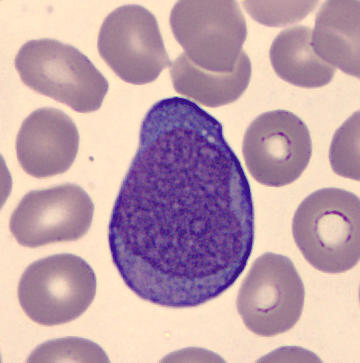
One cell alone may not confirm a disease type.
Blood smear, cell morphology.
Myeloblast.